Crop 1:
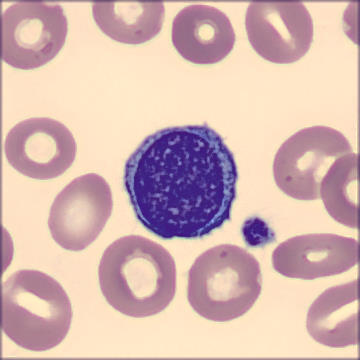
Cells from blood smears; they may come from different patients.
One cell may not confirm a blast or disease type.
Lymphocyte.
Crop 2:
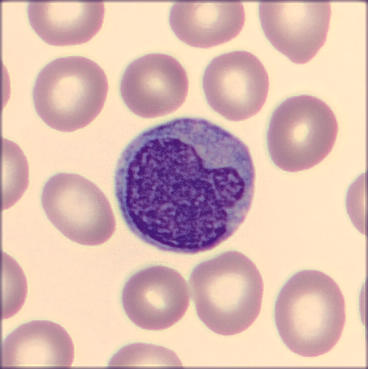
Monocyte.
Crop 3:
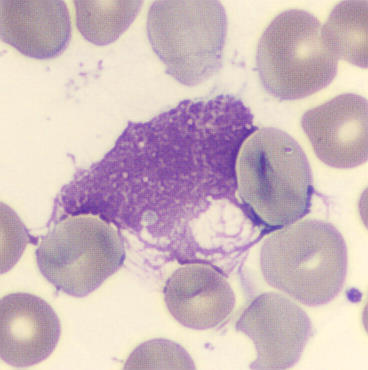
Lysed cell.
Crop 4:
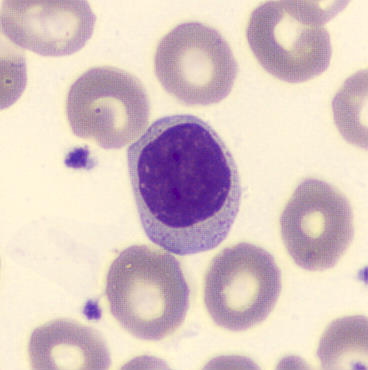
Lymphocyte.
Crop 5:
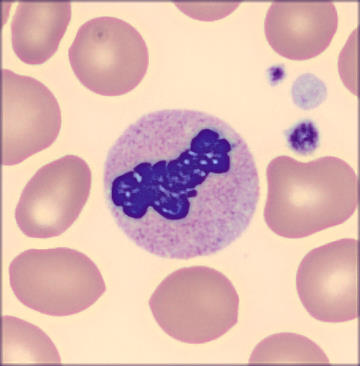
Neutrophil.
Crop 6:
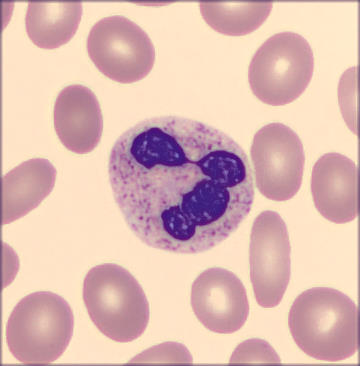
Neutrophil.
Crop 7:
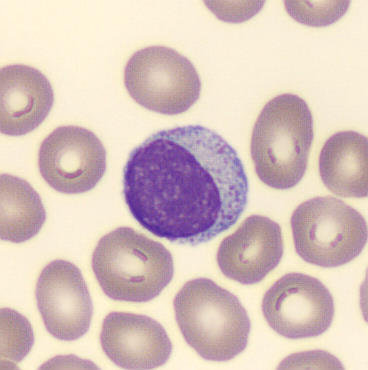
Large granular lymphocyte.
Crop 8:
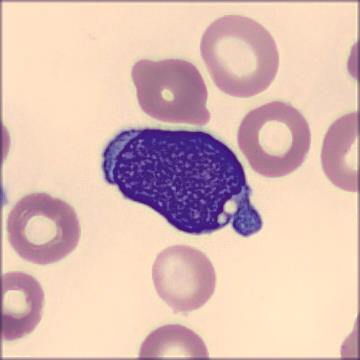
Undifferentiated blast.